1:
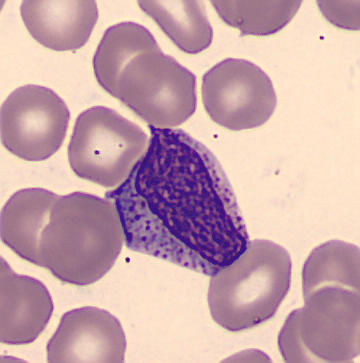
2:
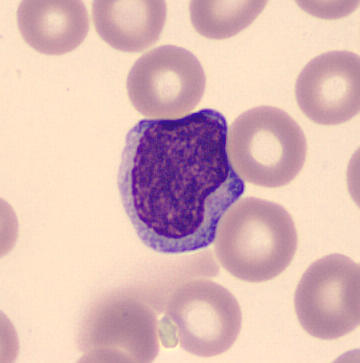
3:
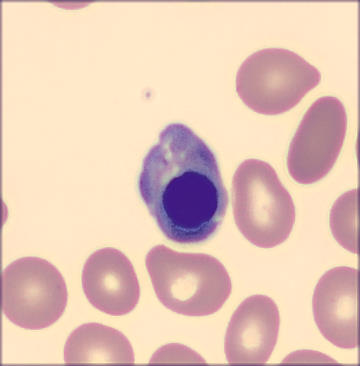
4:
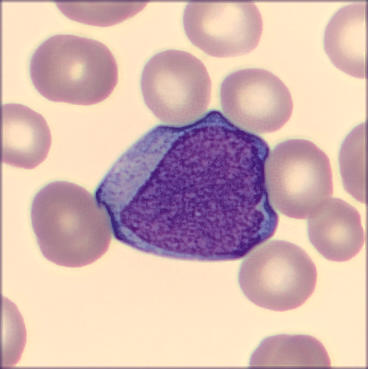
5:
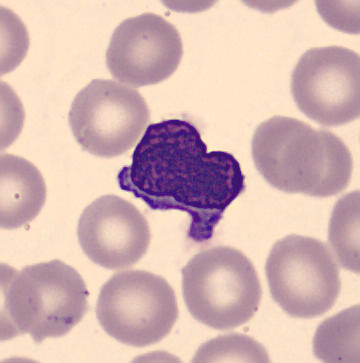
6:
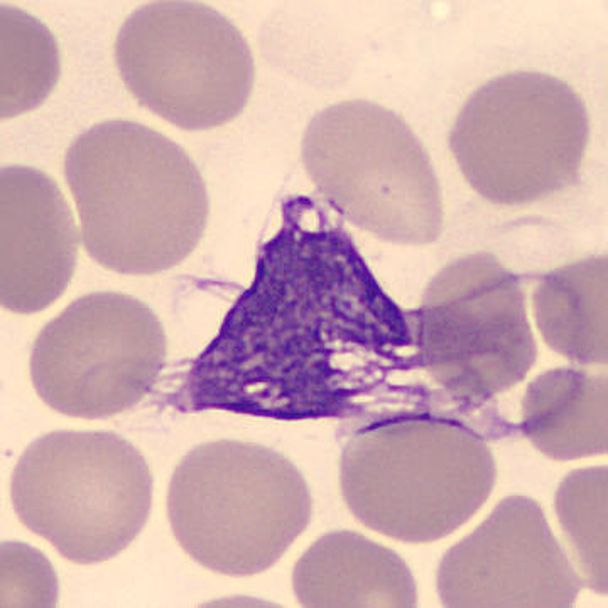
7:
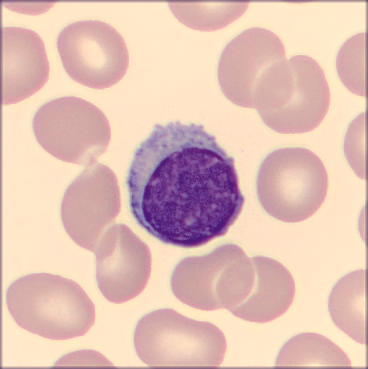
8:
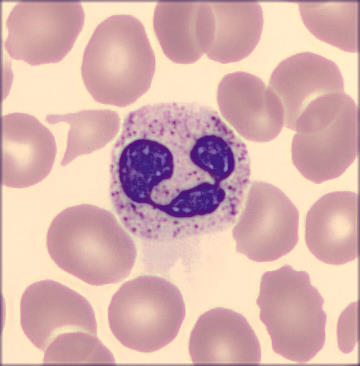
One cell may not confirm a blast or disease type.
Cells from blood smears; they may come from different patients.
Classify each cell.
1: myelocyte
2: chronic lymphocytic leukemia cell
3: erythroblast
4: myeloblast
5: Sézary cell
6: lysed cell
7: lymphocyte
8: neutrophil